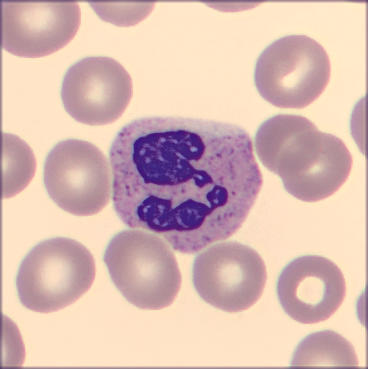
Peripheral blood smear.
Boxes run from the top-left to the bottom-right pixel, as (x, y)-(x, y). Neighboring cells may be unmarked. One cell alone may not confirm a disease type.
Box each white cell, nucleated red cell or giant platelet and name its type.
Neutrophil: (107, 114)-(262, 257)